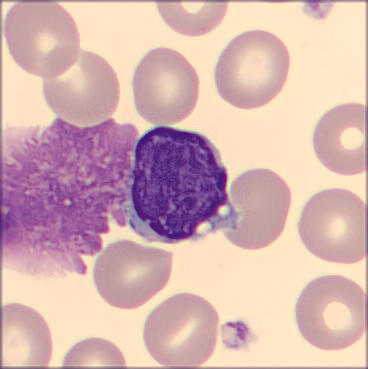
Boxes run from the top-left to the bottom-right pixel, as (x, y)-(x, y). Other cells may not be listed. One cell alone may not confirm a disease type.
Stained blood film.
(1, 111)-(127, 261): lysed cell
(129, 123)-(228, 246): chronic lymphocytic leukemia cell